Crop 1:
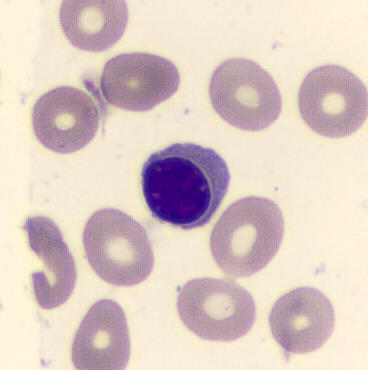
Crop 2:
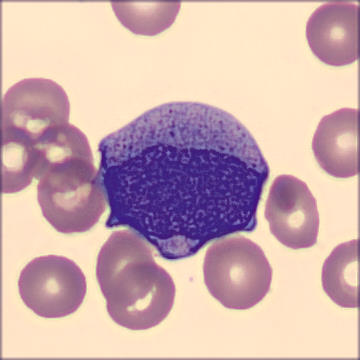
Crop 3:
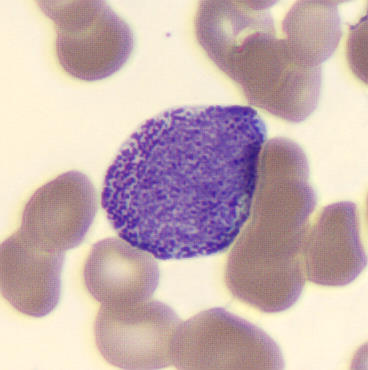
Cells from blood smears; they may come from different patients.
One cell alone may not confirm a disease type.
Crop 1: erythroblast
Crop 2: acute promyelocytic leukemia (AML-M3) cell
Crop 3: promyelocyte